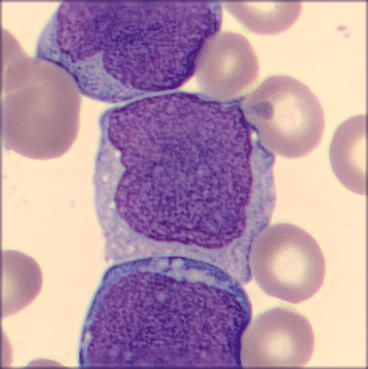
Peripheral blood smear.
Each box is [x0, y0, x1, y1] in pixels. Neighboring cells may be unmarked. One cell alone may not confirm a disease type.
[26, 0, 244, 92]: monoblast
[64, 268, 272, 362]: monoblast
[90, 89, 272, 289]: monoblast
3 cells are marked: monoblast (3).